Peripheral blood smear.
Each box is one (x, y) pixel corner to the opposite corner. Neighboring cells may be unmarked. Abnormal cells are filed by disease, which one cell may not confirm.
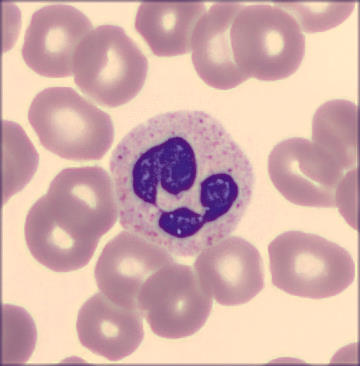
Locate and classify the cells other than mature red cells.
Neutrophil: (110, 106) to (253, 257)